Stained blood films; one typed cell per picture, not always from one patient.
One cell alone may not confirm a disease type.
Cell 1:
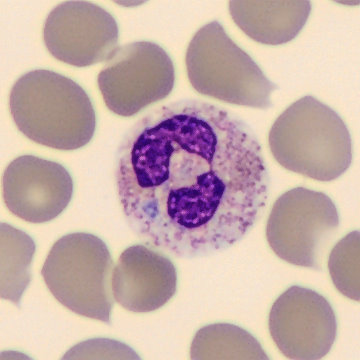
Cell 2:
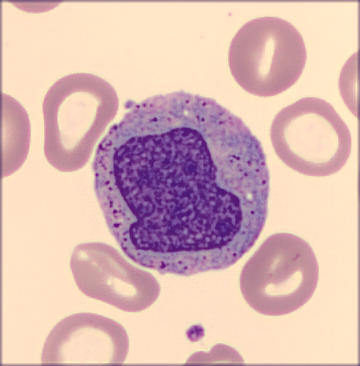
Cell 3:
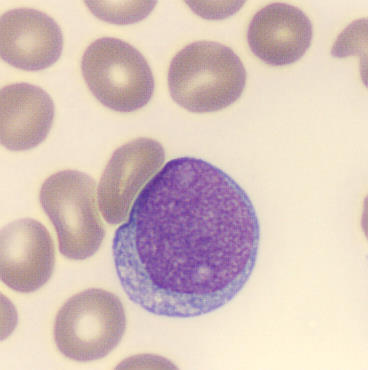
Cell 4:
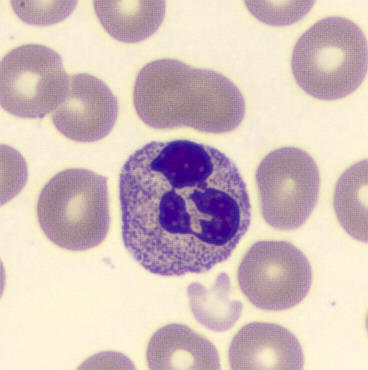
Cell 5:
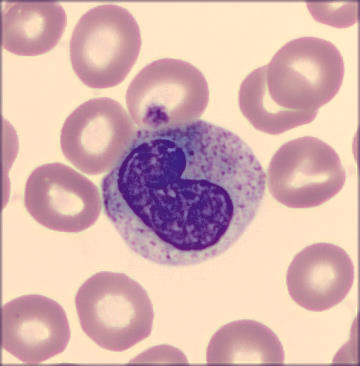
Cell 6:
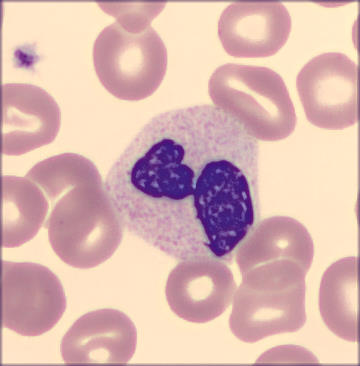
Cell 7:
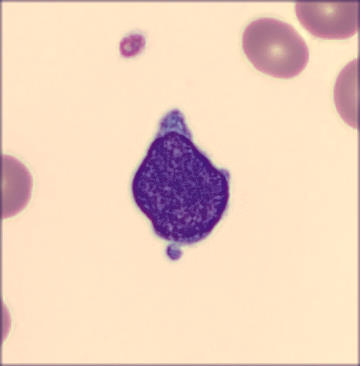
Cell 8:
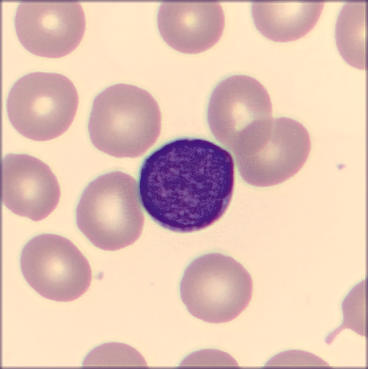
Cell 1: neutrophil
Cell 2: monocyte
Cell 3: undifferentiated blast
Cell 4: neutrophil
Cell 5: metamyelocyte
Cell 6: neutrophil
Cell 7: lymphoblast
Cell 8: chronic lymphocytic leukemia cell